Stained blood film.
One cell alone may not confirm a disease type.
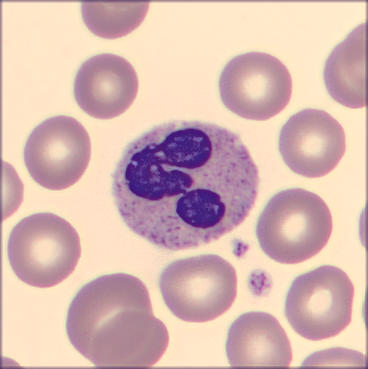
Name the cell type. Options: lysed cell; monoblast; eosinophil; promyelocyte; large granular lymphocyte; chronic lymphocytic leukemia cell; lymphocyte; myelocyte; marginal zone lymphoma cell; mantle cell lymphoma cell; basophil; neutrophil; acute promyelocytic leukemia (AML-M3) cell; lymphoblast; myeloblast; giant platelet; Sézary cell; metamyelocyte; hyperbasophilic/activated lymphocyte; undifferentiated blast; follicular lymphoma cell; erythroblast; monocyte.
The cell is a neutrophil.